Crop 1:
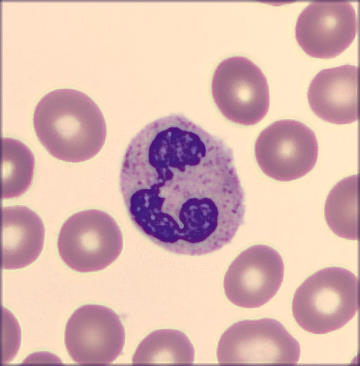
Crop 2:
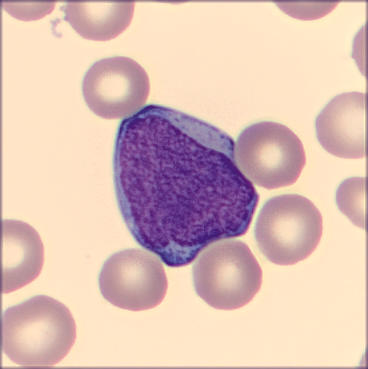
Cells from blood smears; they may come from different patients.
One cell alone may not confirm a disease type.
Crop 1: neutrophil
Crop 2: undifferentiated blast